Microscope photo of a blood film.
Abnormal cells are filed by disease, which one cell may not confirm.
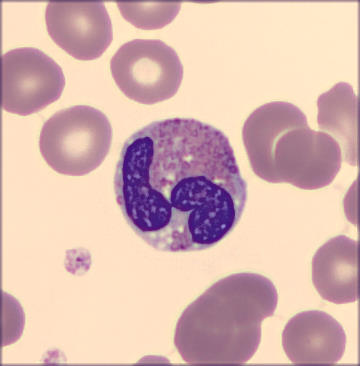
The cell is an eosinophil.